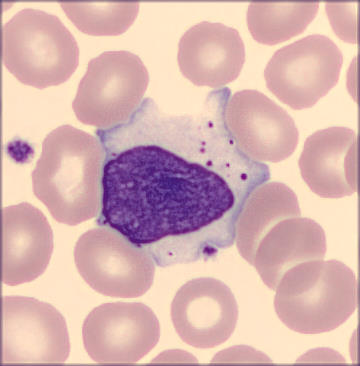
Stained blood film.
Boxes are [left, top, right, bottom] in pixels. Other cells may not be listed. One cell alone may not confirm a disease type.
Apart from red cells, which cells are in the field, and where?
Large granular lymphocyte: [95, 104, 249, 268]